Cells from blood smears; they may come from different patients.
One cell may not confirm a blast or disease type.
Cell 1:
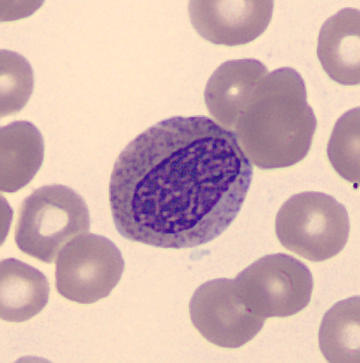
Myelocyte.
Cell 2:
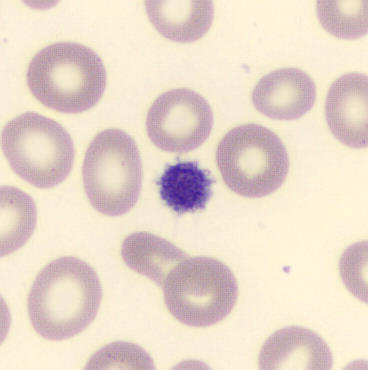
Giant platelet.
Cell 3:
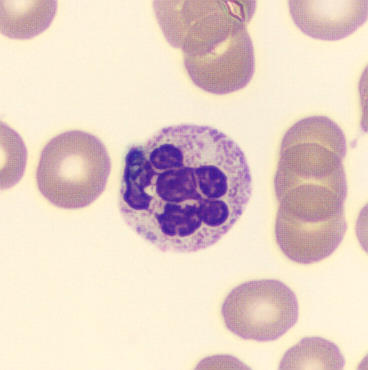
Neutrophil.
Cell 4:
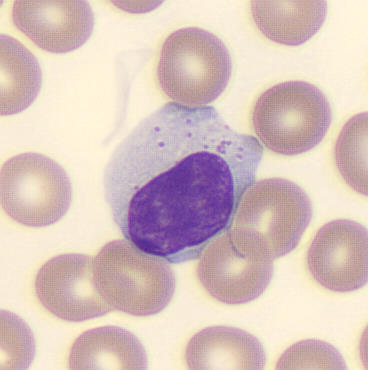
Large granular lymphocyte.
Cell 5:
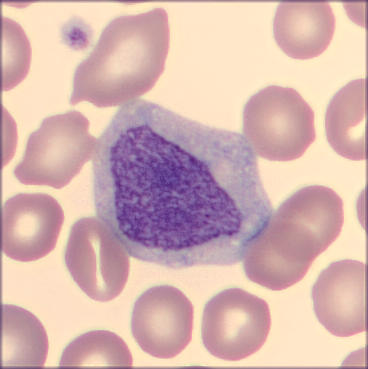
Monocyte.
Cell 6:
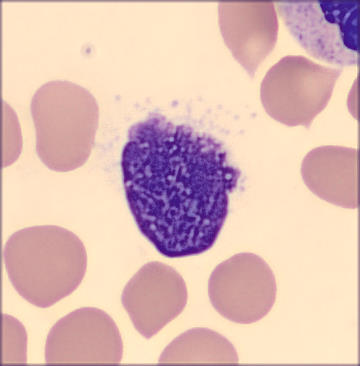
Lysed cell.